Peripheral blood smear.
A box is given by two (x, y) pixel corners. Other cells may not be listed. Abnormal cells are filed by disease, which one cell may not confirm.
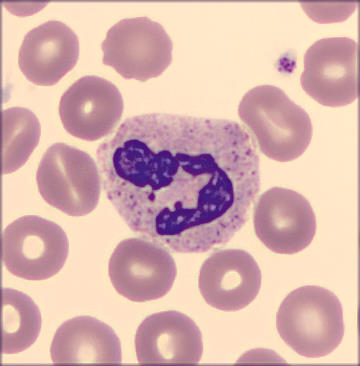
Neutrophil: (96, 110)-(259, 257)